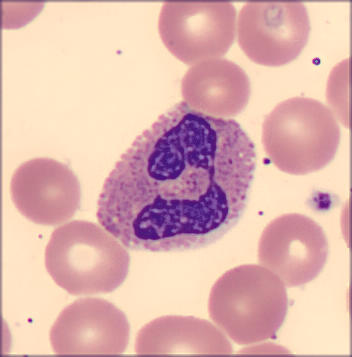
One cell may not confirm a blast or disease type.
Blood smear, cell morphology.
This is an eosinophil.